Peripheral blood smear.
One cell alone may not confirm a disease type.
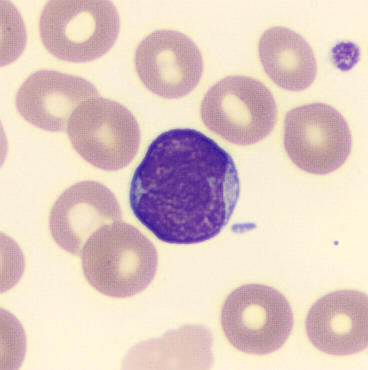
Cell type: mantle cell lymphoma cell.